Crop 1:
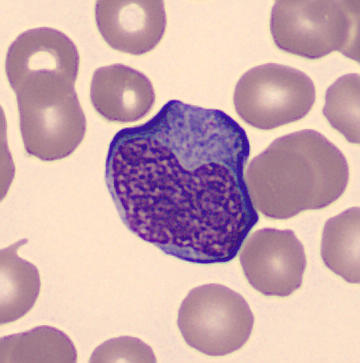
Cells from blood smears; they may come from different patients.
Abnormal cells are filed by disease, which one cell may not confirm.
Hyperbasophilic/activated lymphocyte.
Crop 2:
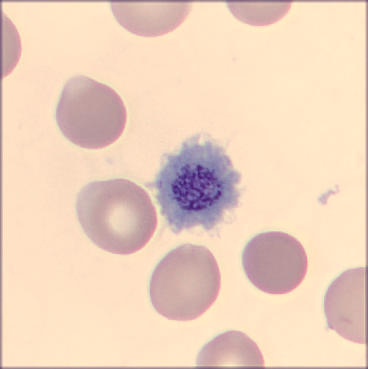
Giant platelet.